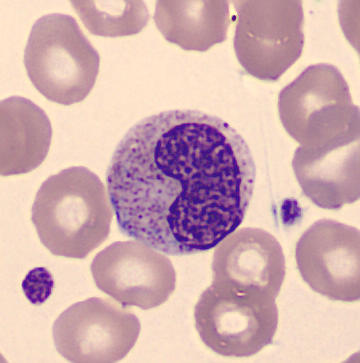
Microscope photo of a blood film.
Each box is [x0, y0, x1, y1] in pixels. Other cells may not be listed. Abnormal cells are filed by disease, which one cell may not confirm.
Metamyelocyte: [105, 104, 257, 255]